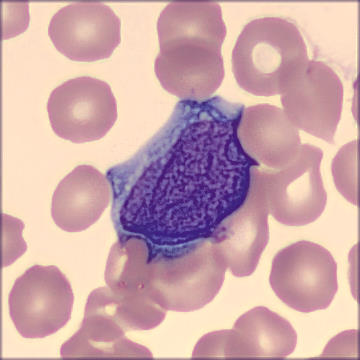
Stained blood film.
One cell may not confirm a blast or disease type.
Classified as a lymphoblast.